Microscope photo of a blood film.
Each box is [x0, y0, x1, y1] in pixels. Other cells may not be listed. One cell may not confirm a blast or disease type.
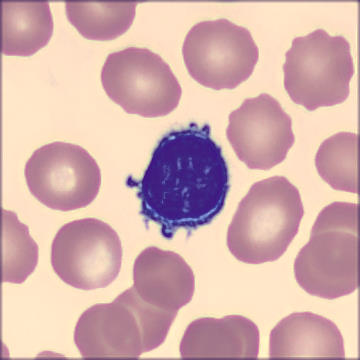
[137, 120, 231, 237]: chronic lymphocytic leukemia cell